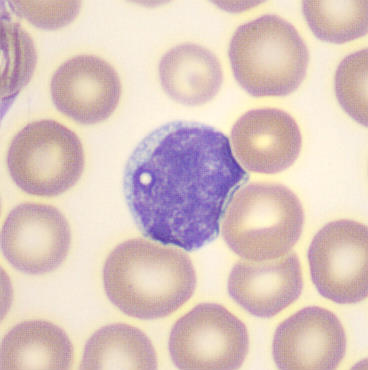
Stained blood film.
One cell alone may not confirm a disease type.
The cell is a chronic lymphocytic leukemia cell.